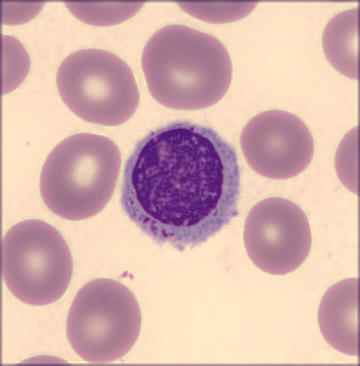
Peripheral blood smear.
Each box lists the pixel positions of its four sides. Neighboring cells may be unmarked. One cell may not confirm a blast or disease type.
Large granular lymphocyte: left=119, top=120, right=241, bottom=248